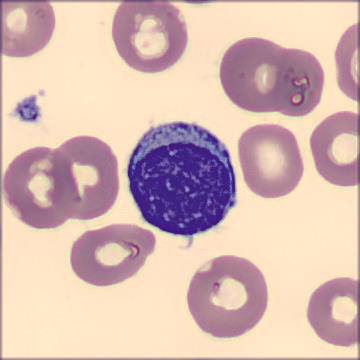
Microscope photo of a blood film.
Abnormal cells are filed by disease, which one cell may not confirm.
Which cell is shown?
Lymphocyte.